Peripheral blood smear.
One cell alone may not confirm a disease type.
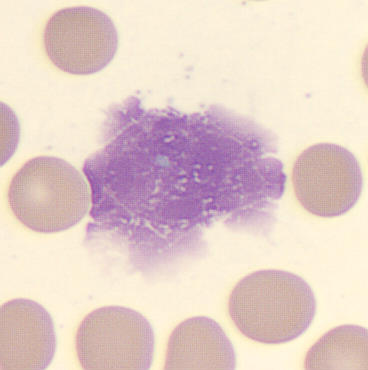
Lysed cell.